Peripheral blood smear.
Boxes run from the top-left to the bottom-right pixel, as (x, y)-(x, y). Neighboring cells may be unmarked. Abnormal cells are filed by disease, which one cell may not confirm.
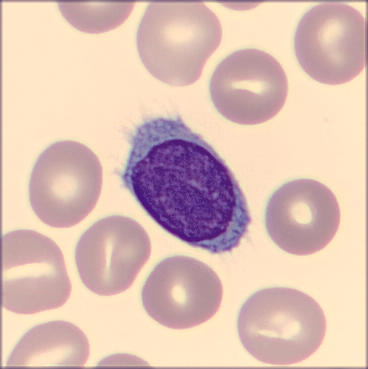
Marginal zone lymphoma cell: (121, 114)-(250, 253)